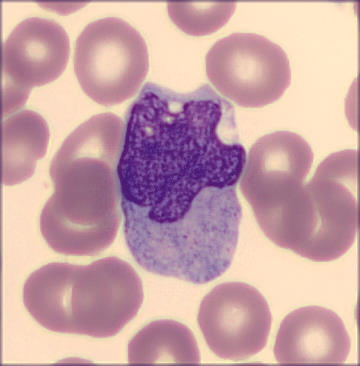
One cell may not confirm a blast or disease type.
Microscope photo of a blood film.
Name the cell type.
This is a monocyte.